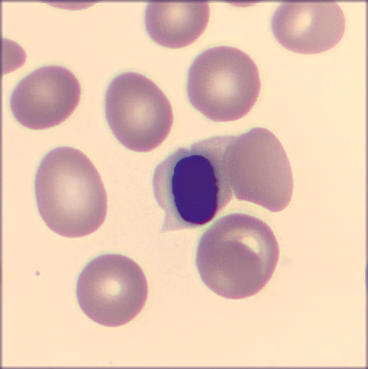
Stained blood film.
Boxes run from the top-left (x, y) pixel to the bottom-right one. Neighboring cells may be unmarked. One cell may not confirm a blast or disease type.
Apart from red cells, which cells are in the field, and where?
Erythroblast: (151, 136) to (236, 230)